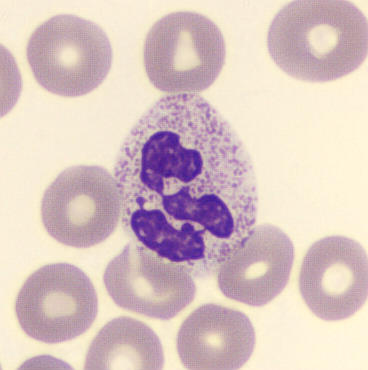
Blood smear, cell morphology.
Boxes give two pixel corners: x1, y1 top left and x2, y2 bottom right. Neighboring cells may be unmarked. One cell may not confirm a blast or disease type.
x1=113 y1=88 x2=259 y2=288: neutrophil